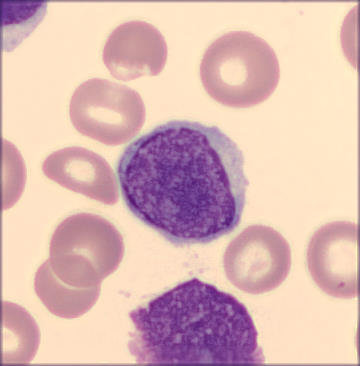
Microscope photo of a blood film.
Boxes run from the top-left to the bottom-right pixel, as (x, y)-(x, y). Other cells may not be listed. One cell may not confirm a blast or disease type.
Chronic lymphocytic leukemia cell: (0, 1)-(52, 54)
Chronic lymphocytic leukemia cell: (116, 117)-(249, 247)